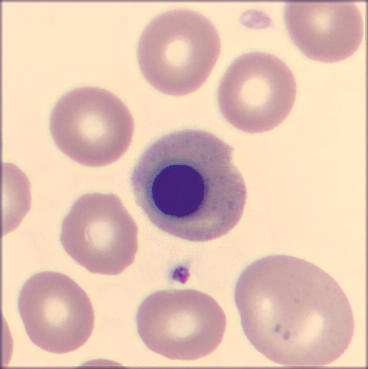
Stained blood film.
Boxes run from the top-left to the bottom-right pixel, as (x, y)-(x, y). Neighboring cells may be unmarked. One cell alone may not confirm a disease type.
Erythroblast: (130, 127)-(245, 241)